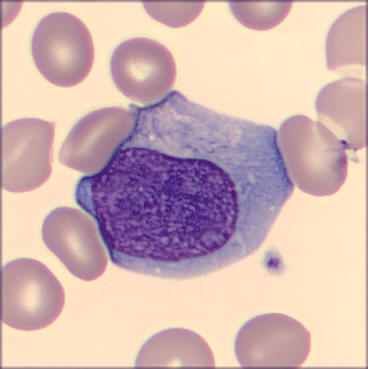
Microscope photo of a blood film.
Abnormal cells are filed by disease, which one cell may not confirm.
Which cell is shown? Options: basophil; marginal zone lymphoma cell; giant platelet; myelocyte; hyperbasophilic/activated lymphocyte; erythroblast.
The cell is a hyperbasophilic/activated lymphocyte.